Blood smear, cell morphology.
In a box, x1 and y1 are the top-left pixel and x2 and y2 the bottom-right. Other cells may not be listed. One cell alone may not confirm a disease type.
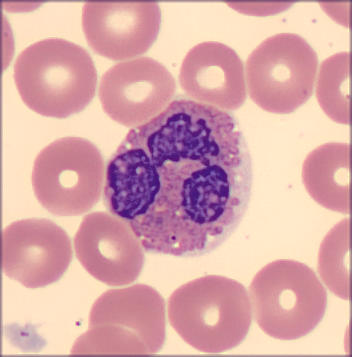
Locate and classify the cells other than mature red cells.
Eosinophil: x1=104 y1=99 x2=255 y2=259